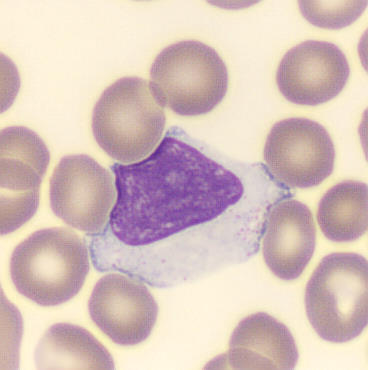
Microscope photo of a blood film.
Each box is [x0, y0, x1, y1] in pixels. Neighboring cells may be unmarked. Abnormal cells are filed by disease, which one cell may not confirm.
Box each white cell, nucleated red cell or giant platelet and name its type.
Hyperbasophilic/activated lymphocyte: [88, 124, 273, 291]